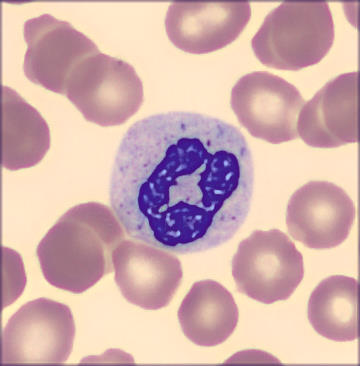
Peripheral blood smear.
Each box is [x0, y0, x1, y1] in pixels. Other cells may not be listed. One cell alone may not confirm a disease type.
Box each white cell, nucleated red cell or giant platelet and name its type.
Neutrophil: [108, 107, 255, 255]